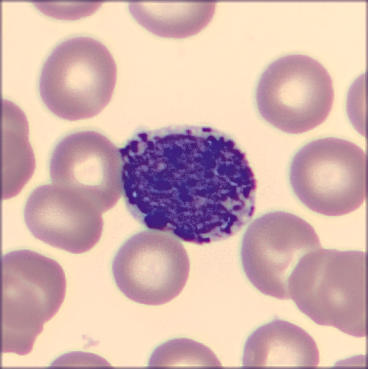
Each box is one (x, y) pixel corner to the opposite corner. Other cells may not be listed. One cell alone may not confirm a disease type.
Stained blood film.
(118, 121) to (258, 246): basophil